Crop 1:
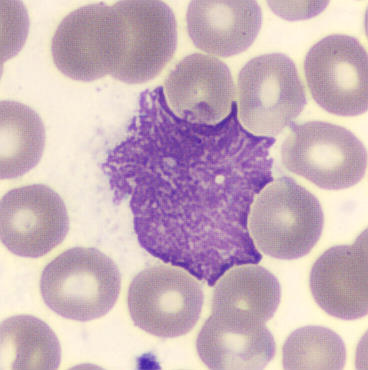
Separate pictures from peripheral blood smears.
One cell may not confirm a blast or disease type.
Lysed cell.
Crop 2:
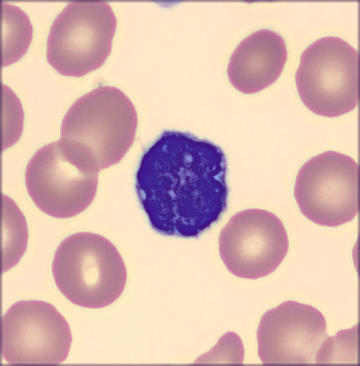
Follicular lymphoma cell.
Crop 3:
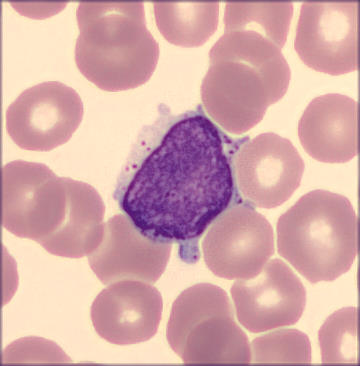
Large granular lymphocyte.
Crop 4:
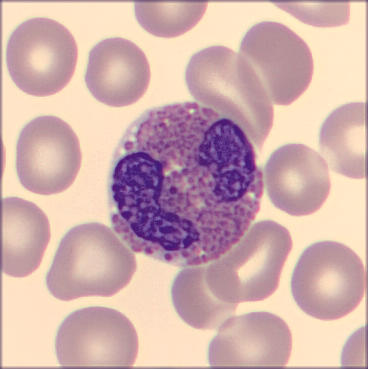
Eosinophil.